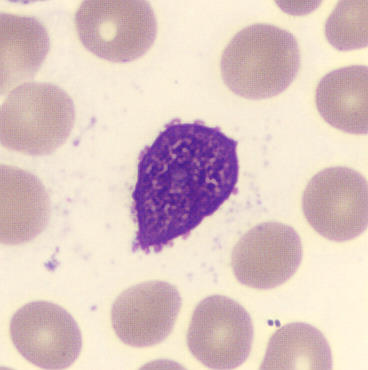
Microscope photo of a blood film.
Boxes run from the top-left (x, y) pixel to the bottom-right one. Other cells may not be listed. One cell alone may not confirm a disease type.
(127, 116) to (241, 256): lysed cell